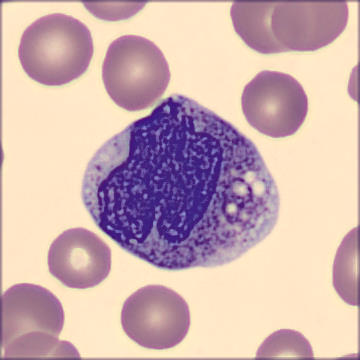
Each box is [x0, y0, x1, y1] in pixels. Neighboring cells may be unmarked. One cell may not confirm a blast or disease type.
Stained blood film.
[80, 92, 282, 272]: acute promyelocytic leukemia (AML-M3) cell